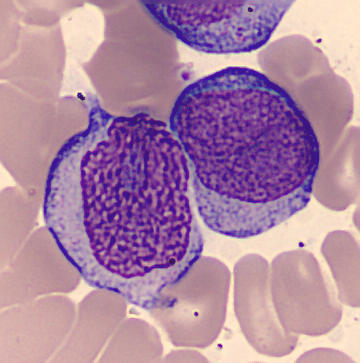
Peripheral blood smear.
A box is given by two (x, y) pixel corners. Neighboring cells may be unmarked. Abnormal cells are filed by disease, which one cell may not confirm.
(41, 92)-(202, 312): monoblast
(166, 65)-(321, 239): monoblast